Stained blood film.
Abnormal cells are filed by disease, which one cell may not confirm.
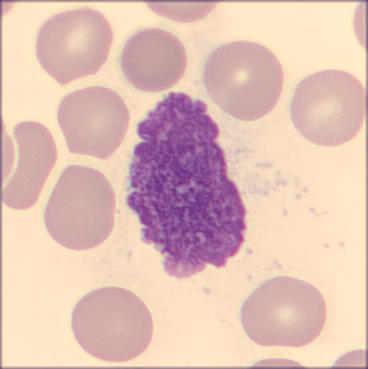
Cell type: lysed cell.